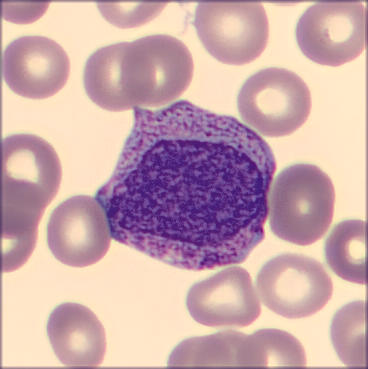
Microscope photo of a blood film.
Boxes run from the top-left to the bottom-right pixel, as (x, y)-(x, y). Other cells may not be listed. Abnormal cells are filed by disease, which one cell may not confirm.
Myelocyte: (93, 99)-(277, 273)